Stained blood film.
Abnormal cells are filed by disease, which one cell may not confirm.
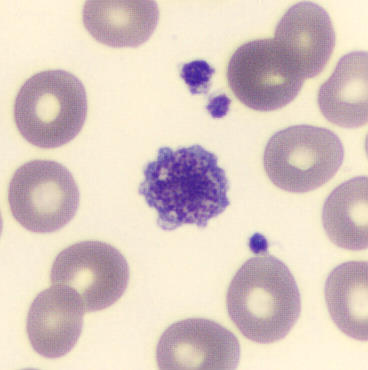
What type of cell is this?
Giant platelet.